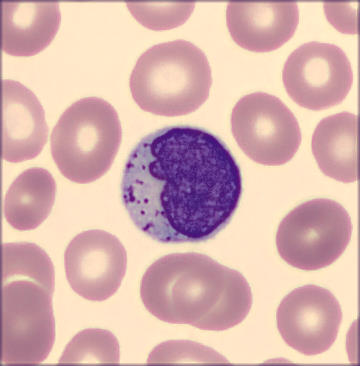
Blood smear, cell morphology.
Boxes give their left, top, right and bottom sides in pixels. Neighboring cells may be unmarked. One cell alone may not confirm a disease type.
Large granular lymphocyte: left=118, top=123, right=244, bottom=245